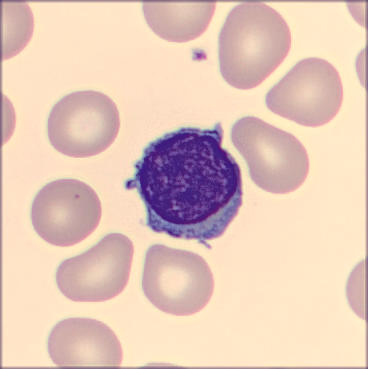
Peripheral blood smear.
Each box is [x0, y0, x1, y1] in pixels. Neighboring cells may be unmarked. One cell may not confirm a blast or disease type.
[131, 122, 244, 243]: chronic lymphocytic leukemia cell